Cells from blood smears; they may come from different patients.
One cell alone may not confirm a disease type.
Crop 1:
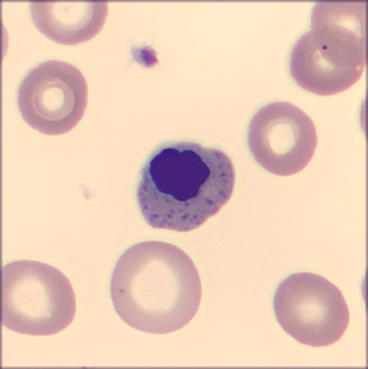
Erythroblast.
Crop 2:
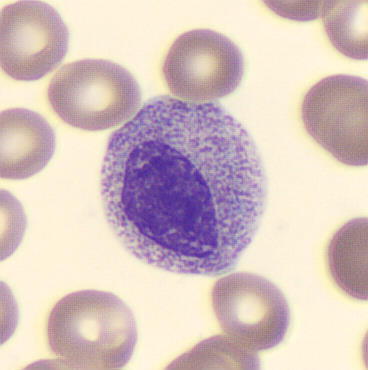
Myelocyte.
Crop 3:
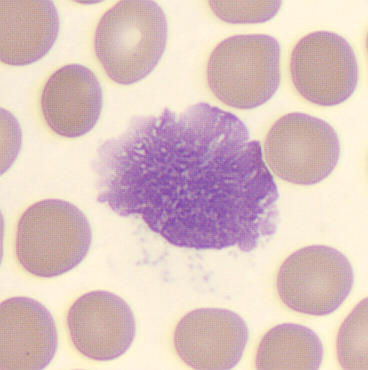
Lysed cell.
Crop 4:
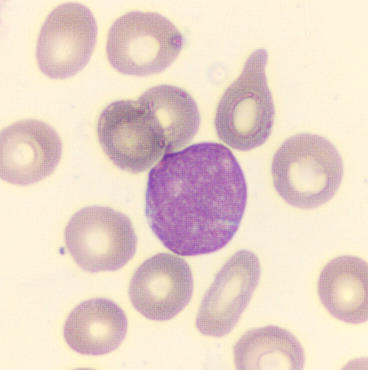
Lymphoblast.
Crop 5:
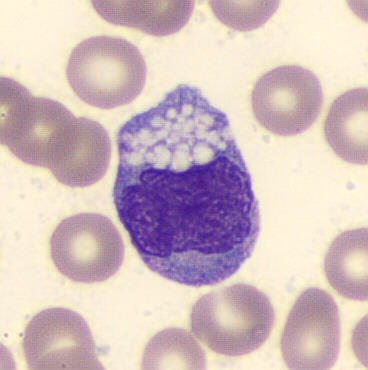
Monocyte.
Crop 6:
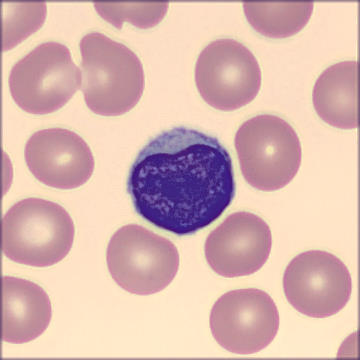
Chronic lymphocytic leukemia cell.